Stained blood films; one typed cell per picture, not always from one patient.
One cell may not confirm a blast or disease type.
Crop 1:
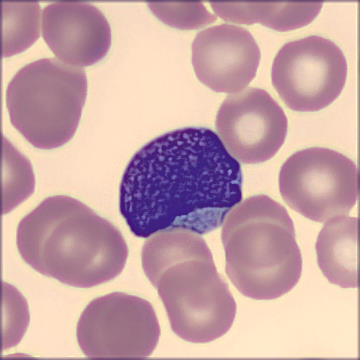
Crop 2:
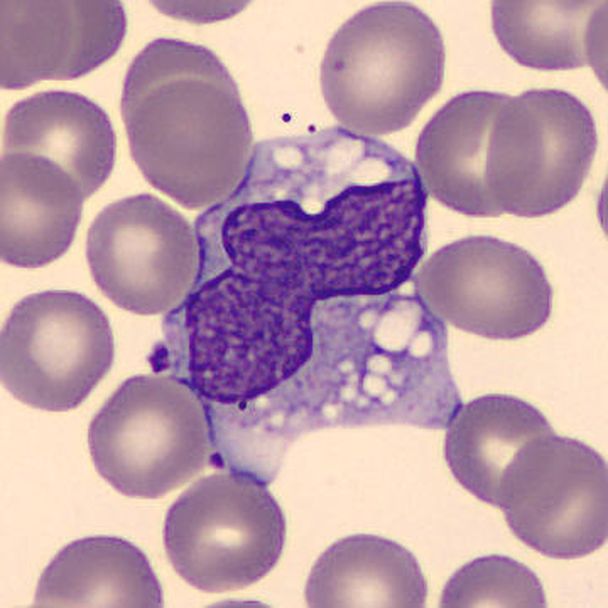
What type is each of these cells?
Crop 1: myeloblast
Crop 2: monocyte